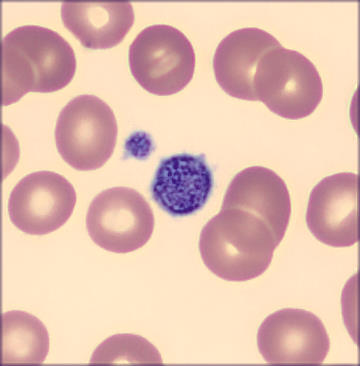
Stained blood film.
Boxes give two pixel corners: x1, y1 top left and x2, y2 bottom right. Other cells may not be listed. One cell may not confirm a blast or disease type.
Giant platelet: x1=150 y1=153 x2=215 y2=217